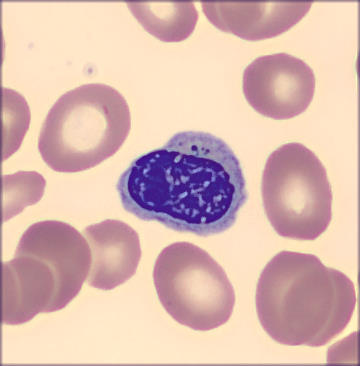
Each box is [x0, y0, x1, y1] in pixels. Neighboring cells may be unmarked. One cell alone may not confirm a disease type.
Peripheral blood smear.
Erythroblast: [118, 128, 248, 238]